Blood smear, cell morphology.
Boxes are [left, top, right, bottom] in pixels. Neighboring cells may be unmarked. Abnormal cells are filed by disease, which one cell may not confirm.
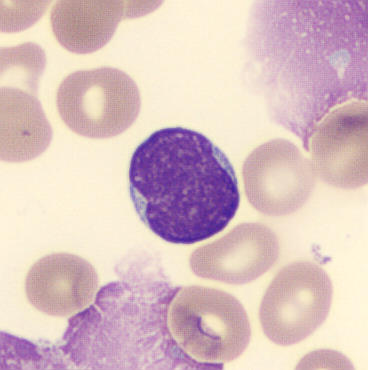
3 cells are marked: lysed cell (2) and mantle cell lymphoma cell (1).
[47, 255, 224, 370]: lysed cell
[127, 124, 242, 246]: mantle cell lymphoma cell
[253, 0, 340, 152]: lysed cell